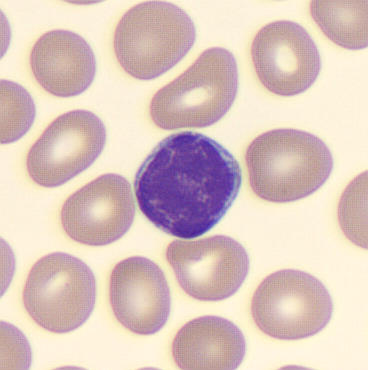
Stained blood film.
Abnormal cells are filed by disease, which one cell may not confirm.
Cell type: chronic lymphocytic leukemia cell.